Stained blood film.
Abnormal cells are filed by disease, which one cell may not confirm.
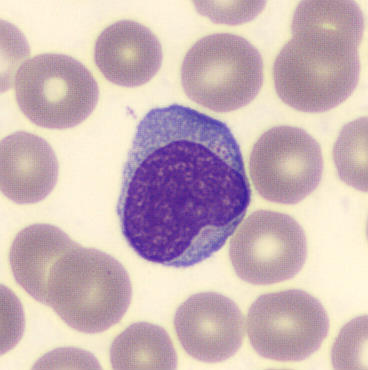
The cell is a hyperbasophilic/activated lymphocyte.